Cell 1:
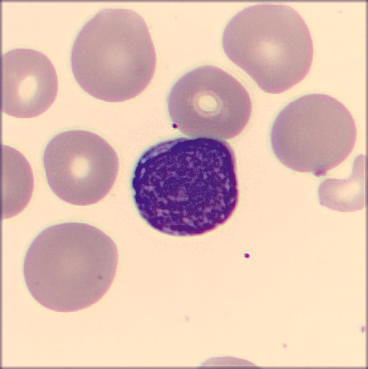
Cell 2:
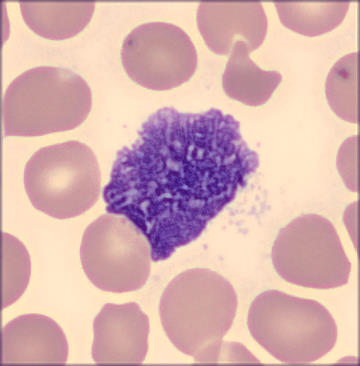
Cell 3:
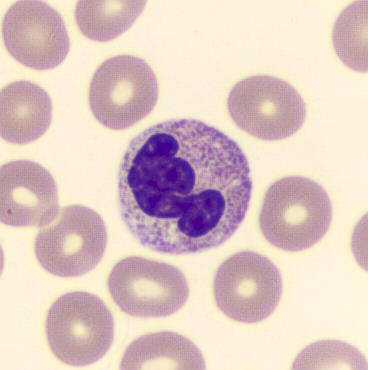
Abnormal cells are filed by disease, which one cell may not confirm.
Separate pictures from peripheral blood smears.
Cell 1: lymphoblast
Cell 2: lysed cell
Cell 3: neutrophil